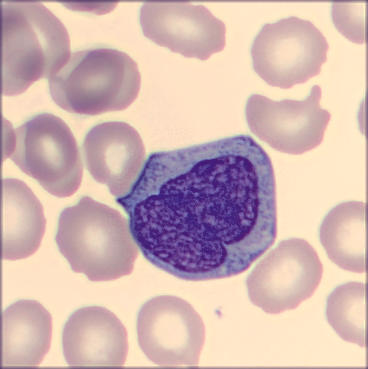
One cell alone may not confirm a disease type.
Microscope photo of a blood film.
Cell type: monocyte.